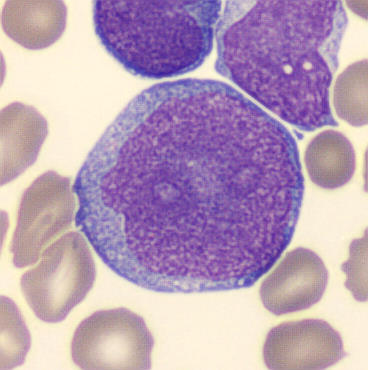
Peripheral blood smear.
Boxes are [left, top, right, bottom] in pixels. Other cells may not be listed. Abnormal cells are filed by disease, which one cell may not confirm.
Monoblast: [75, 71, 305, 297]
Monoblast: [224, 0, 347, 114]